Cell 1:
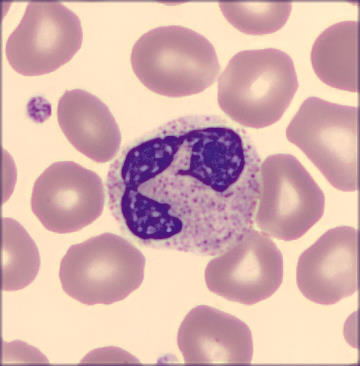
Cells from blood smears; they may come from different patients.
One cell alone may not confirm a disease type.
Neutrophil.
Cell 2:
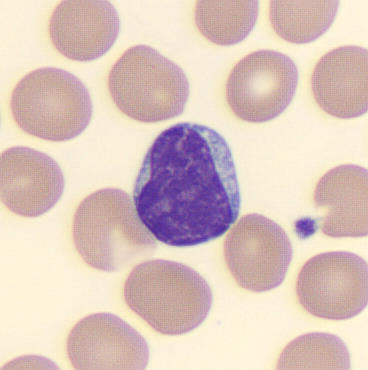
Chronic lymphocytic leukemia cell.
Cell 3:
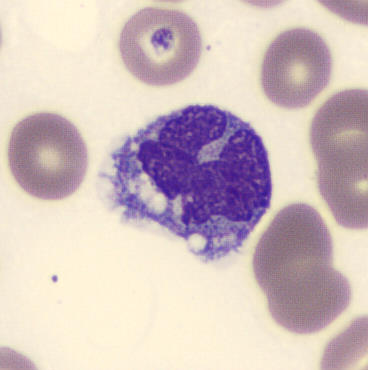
Monocyte.
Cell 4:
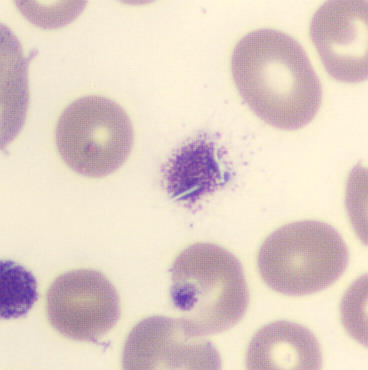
Giant platelet.